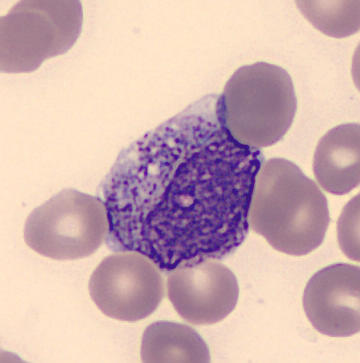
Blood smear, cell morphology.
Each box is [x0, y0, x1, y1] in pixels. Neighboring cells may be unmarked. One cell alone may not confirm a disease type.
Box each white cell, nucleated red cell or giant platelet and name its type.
Myelocyte: [95, 97, 264, 274]